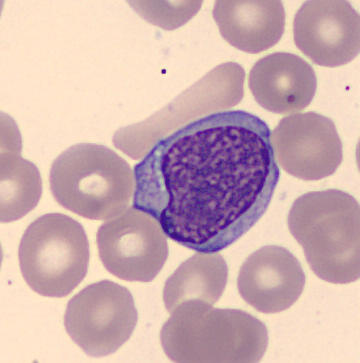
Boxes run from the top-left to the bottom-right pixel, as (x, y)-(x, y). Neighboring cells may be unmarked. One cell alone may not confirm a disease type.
Blood smear, cell morphology.
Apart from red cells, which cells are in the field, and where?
Hyperbasophilic/activated lymphocyte: (131, 108)-(281, 254)